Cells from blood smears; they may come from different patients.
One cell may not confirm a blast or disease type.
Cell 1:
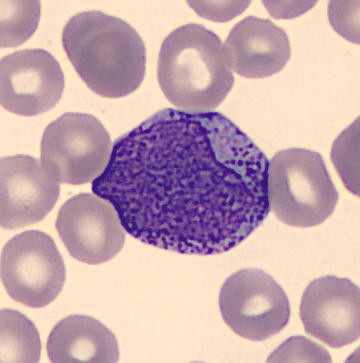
Promyelocyte.
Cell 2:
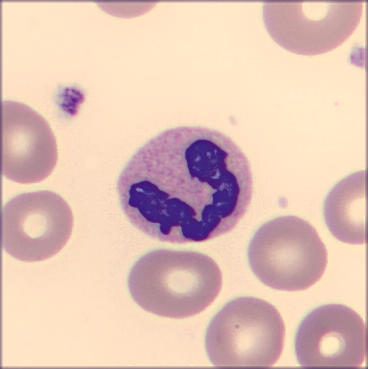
Neutrophil.
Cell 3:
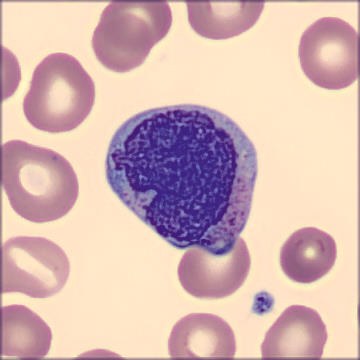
Acute promyelocytic leukemia (AML-M3) cell.
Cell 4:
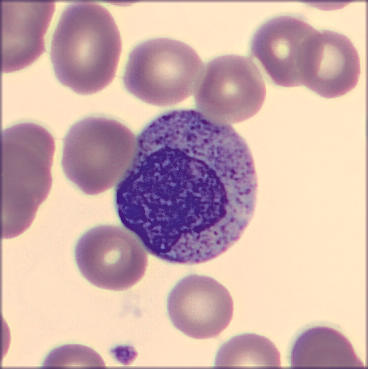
Myelocyte.